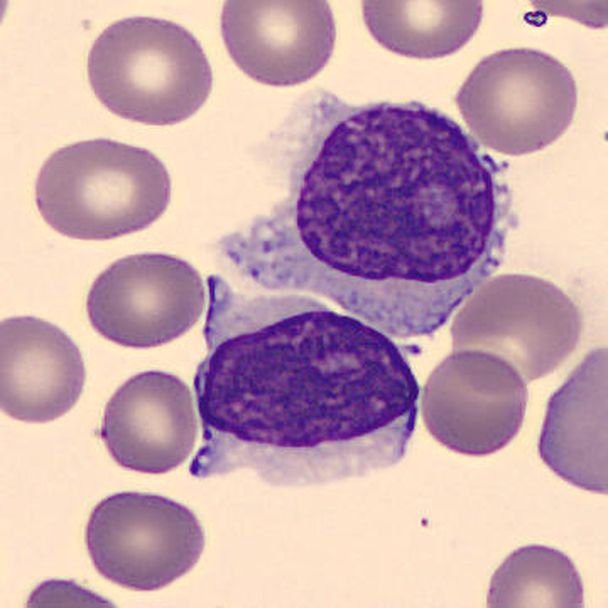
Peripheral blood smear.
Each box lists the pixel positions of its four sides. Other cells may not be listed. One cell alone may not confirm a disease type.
Marginal zone lymphoma cell: left=195, top=295, right=421, bottom=490
Marginal zone lymphoma cell: left=201, top=94, right=504, bottom=476